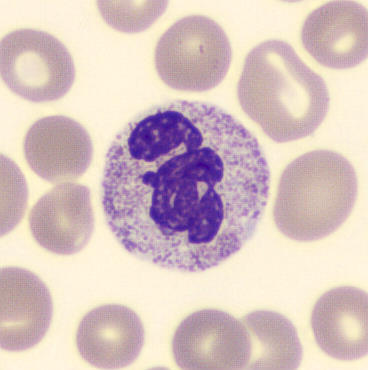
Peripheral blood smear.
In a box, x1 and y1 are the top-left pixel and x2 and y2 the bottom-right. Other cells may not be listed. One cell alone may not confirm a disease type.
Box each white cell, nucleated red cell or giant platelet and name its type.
Neutrophil: x1=95 y1=96 x2=272 y2=276